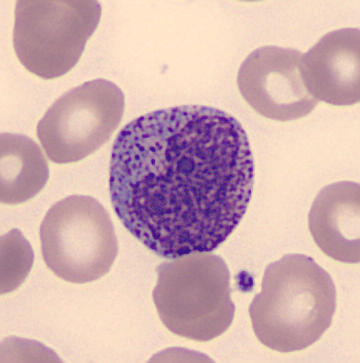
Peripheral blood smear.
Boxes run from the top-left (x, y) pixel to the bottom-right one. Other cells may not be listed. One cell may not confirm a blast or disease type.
Promyelocyte: (107, 101) to (256, 258)